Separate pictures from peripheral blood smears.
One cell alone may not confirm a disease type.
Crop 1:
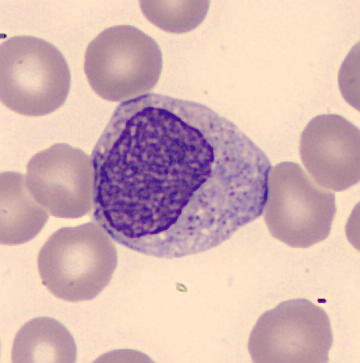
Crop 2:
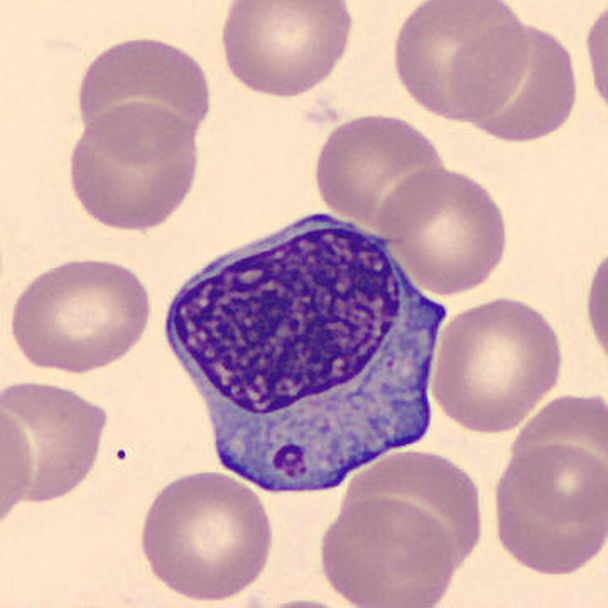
Crop 1: myelocyte
Crop 2: hyperbasophilic/activated lymphocyte